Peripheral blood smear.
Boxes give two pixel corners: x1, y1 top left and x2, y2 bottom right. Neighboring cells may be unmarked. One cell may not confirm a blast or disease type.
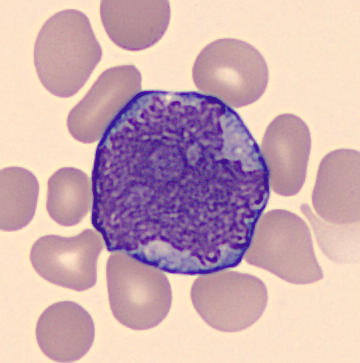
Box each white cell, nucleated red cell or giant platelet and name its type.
Lymphoblast: x1=88 y1=84 x2=268 y2=278